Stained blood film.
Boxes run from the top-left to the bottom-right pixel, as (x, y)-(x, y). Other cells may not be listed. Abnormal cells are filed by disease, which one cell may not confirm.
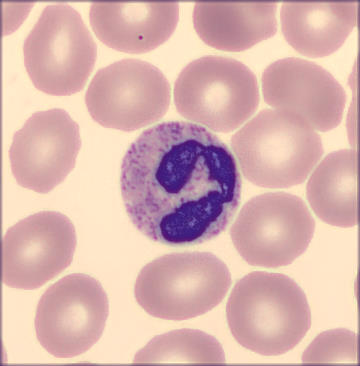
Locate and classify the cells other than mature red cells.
Neutrophil: (117, 120)-(241, 246)